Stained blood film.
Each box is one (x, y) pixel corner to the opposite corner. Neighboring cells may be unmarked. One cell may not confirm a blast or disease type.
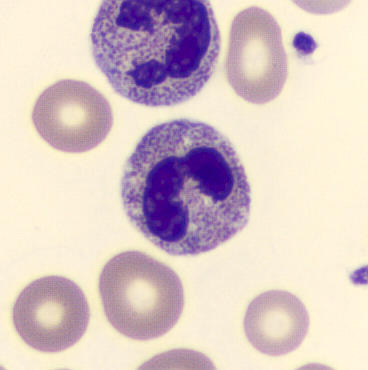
Neutrophil: (89, 0) to (222, 110)
Neutrophil: (118, 115) to (255, 260)